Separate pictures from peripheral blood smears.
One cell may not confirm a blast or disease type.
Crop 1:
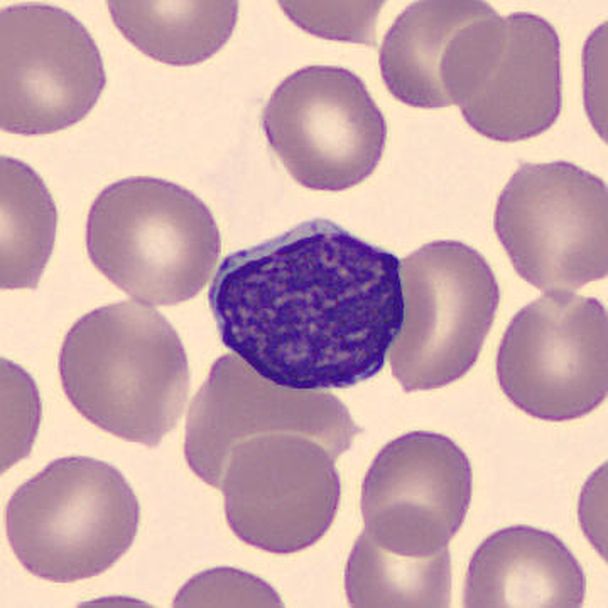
Chronic lymphocytic leukemia cell.
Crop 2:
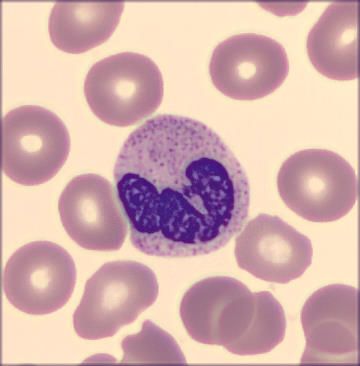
Neutrophil.